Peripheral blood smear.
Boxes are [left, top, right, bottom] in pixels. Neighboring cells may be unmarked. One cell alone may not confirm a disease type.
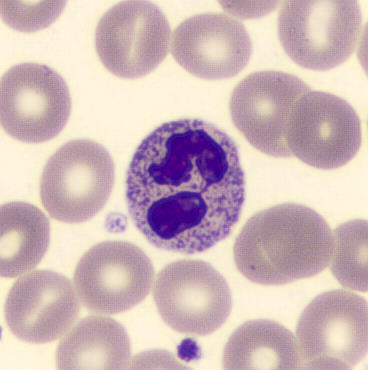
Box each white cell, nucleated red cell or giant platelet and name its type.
Neutrophil: [123, 114, 248, 254]